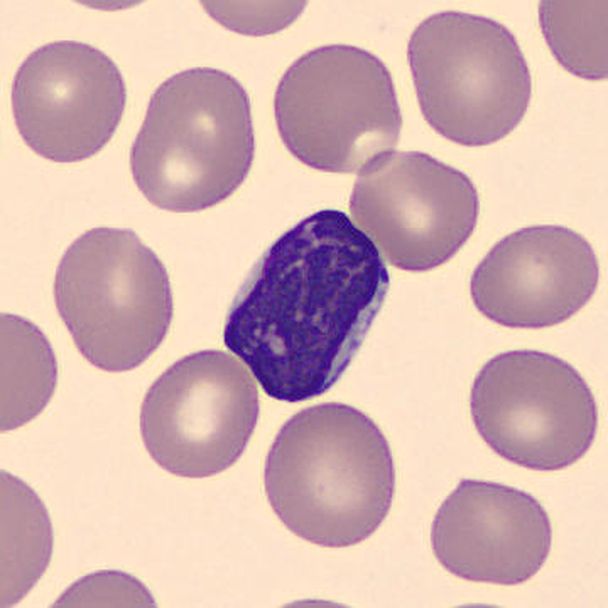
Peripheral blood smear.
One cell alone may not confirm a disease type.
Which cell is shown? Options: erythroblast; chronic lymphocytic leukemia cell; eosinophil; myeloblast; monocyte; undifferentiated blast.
This is a chronic lymphocytic leukemia cell.